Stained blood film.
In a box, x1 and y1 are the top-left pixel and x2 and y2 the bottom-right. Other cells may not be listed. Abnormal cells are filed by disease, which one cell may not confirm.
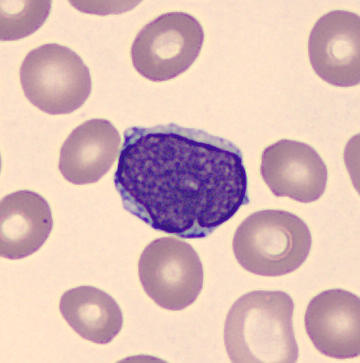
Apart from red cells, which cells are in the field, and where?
Lymphoblast: x1=111 y1=119 x2=249 y2=240